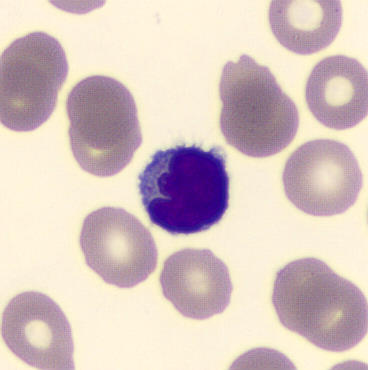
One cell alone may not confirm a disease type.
Microscope photo of a blood film.
Lymphocyte.